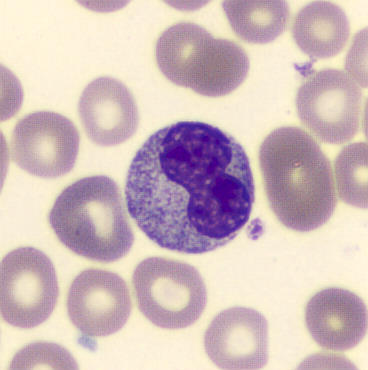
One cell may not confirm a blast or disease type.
Stained blood film.
Classified as a metamyelocyte.